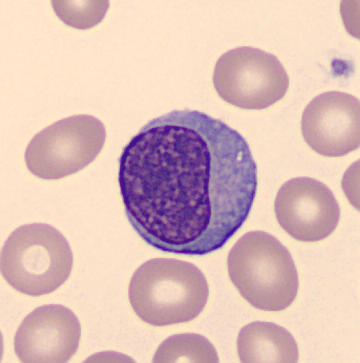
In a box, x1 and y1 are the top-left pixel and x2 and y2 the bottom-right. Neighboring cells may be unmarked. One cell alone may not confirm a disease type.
Peripheral blood smear.
x1=115 y1=107 x2=259 y2=257: hyperbasophilic/activated lymphocyte